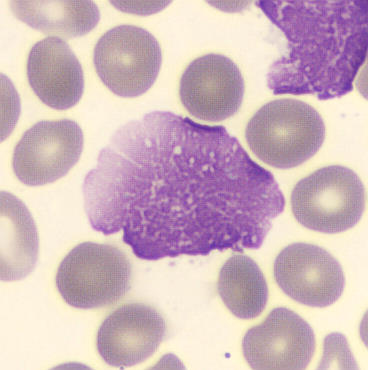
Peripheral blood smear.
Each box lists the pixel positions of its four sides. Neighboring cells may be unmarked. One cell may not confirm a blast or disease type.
Lysed cell: left=83, top=107, right=280, bottom=261